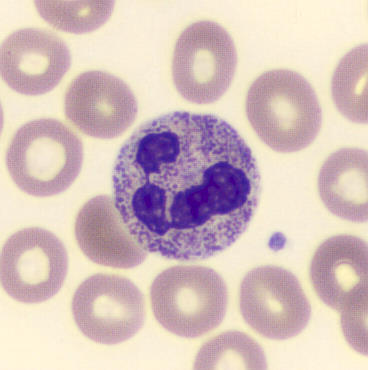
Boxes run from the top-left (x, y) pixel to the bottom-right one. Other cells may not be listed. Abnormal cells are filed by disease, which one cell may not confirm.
Blood smear, cell morphology.
Neutrophil: (110, 108) to (263, 263)